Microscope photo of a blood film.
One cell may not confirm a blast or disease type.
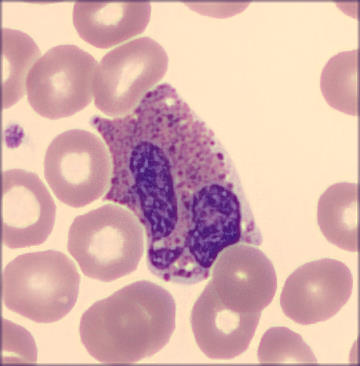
Cell type: eosinophil.